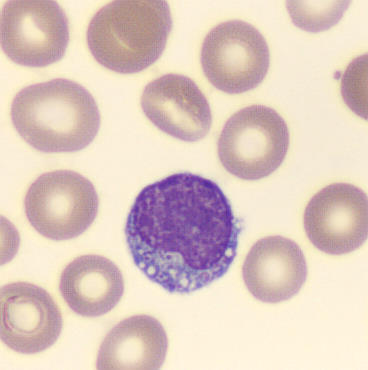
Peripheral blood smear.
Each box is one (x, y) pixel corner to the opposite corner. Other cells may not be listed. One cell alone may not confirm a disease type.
Large granular lymphocyte: (122, 169) to (243, 297)